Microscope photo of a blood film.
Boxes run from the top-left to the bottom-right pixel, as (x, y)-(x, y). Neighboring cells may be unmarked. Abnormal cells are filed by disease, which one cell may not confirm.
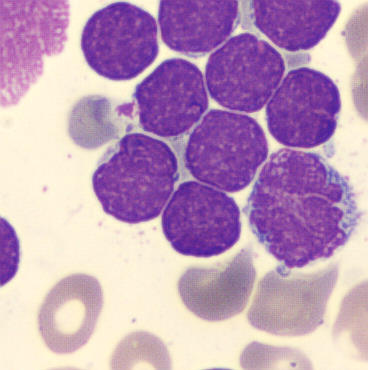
9 cells are marked: follicular lymphoma cell (7), lysed cell (1) and monocyte (1).
(0, 0)-(64, 104): lysed cell
(70, 0)-(157, 77): follicular lymphoma cell
(89, 132)-(179, 224): follicular lymphoma cell
(117, 53)-(197, 130): follicular lymphoma cell
(167, 173)-(235, 255): follicular lymphoma cell
(196, 23)-(290, 113): follicular lymphoma cell
(246, 147)-(348, 265): monocyte
(250, 2)-(330, 45): follicular lymphoma cell
(264, 55)-(344, 152): follicular lymphoma cell